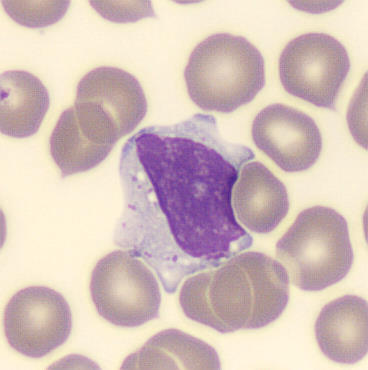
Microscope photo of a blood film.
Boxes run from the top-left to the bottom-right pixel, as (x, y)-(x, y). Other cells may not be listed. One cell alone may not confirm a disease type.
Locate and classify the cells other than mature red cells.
Large granular lymphocyte: (112, 112)-(252, 296)